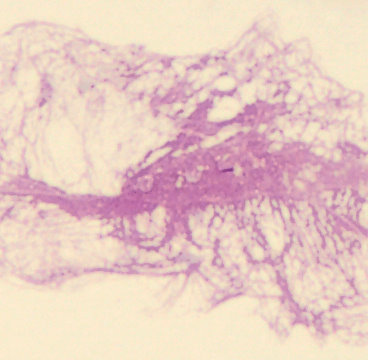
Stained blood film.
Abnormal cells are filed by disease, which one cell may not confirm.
Lysed cell.